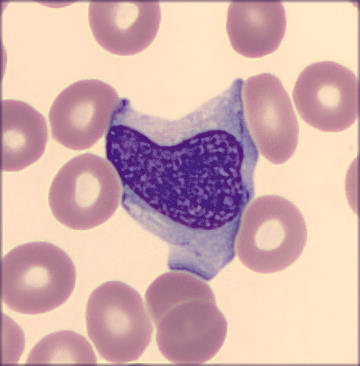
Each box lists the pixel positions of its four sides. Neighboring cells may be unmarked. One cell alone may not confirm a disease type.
Microscope photo of a blood film.
left=105, top=85, right=257, bottom=284: hyperbasophilic/activated lymphocyte